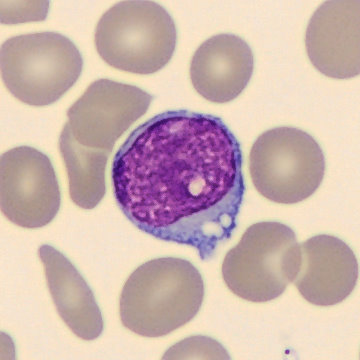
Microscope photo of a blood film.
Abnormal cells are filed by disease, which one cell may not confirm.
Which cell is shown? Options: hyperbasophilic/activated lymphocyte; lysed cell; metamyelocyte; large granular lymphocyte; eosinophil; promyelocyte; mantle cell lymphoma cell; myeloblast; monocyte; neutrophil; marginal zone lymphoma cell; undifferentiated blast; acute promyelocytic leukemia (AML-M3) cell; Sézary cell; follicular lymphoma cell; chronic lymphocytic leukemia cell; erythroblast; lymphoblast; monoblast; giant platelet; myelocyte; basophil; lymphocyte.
Chronic lymphocytic leukemia cell.